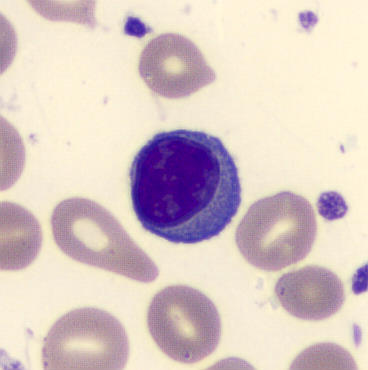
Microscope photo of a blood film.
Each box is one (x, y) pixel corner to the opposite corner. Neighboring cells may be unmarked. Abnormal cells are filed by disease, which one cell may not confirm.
Lymphocyte: (127, 125) to (244, 246)